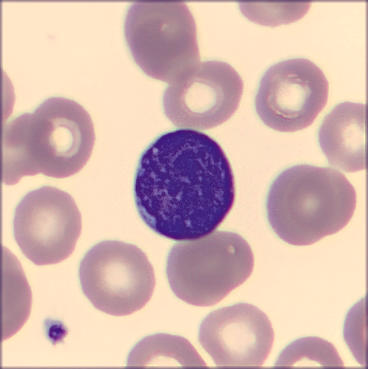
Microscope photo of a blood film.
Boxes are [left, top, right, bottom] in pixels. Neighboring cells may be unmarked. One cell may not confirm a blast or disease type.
Lymphoblast: [131, 127, 236, 241]